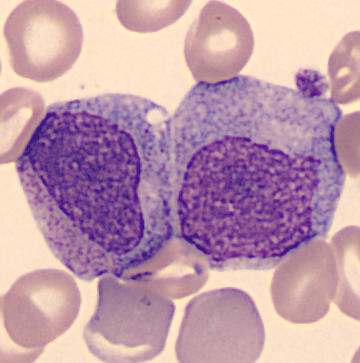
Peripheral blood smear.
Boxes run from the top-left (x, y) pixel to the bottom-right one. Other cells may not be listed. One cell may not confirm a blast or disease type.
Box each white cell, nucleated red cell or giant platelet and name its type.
Promyelocyte: (14, 89) to (179, 283)
Monocyte: (162, 68) to (346, 273)